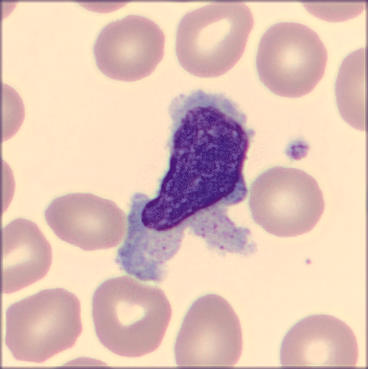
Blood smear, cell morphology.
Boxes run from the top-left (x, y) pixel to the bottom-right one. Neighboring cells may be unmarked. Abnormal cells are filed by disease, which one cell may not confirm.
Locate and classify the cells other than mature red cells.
Large granular lymphocyte: (127, 85) to (251, 276)